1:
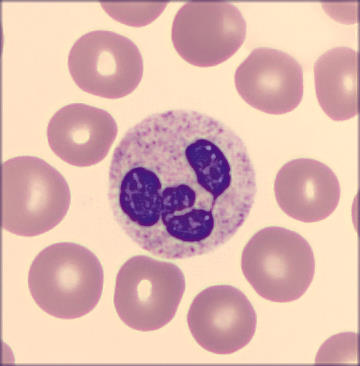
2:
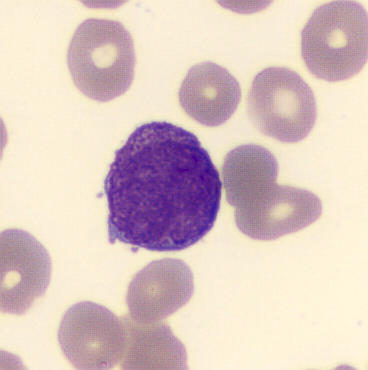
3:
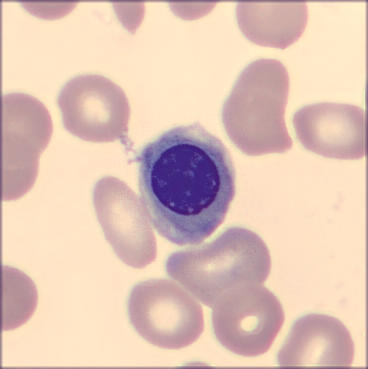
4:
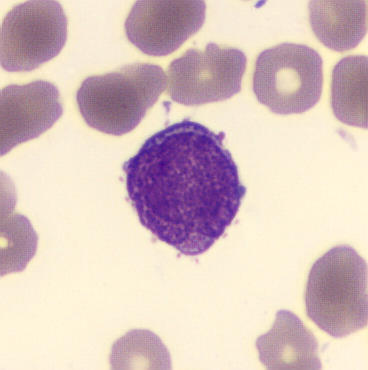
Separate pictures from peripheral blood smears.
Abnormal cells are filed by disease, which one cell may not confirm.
1: neutrophil
2: acute promyelocytic leukemia (AML-M3) cell
3: erythroblast
4: acute promyelocytic leukemia (AML-M3) cell